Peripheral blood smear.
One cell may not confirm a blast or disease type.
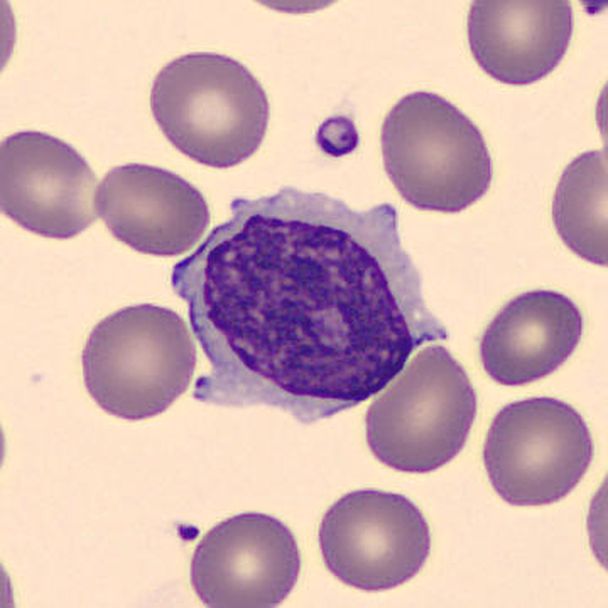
Marginal zone lymphoma cell.